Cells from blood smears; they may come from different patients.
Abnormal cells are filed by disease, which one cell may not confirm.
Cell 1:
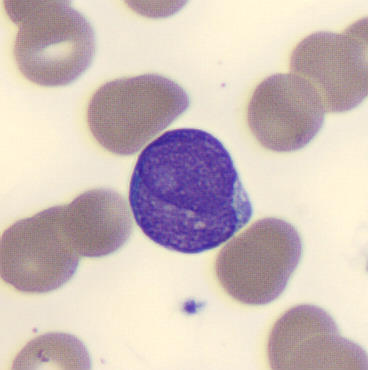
Myeloblast.
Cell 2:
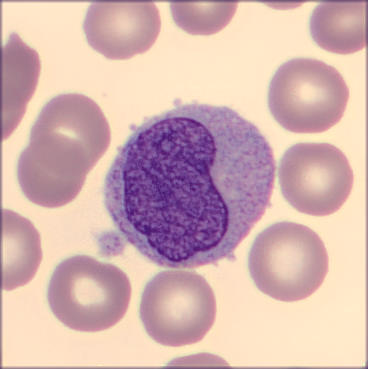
Monocyte.